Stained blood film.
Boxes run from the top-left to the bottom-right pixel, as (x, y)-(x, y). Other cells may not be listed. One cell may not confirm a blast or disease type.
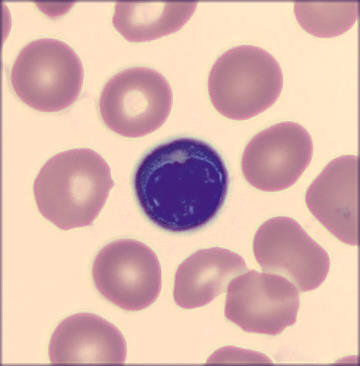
Erythroblast: (131, 134)-(230, 234)